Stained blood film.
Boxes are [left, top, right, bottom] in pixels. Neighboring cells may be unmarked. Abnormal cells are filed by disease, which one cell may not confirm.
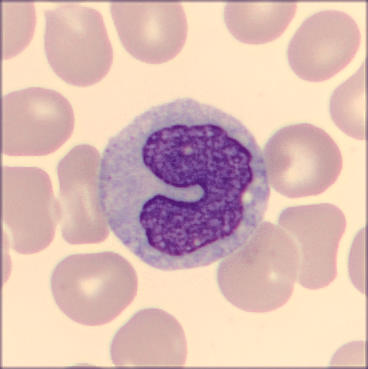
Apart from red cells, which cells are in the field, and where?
Monocyte: [97, 98, 268, 274]